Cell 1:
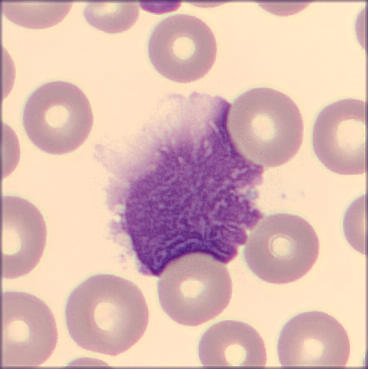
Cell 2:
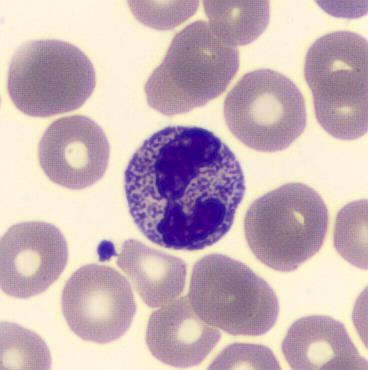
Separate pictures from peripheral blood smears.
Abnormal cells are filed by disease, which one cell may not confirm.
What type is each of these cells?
Cell 1: lysed cell
Cell 2: neutrophil